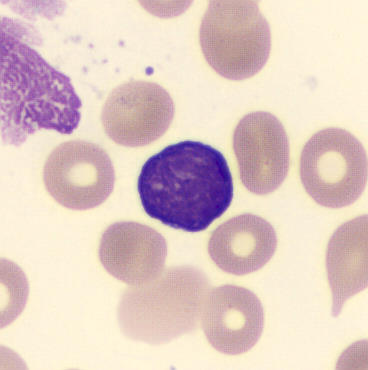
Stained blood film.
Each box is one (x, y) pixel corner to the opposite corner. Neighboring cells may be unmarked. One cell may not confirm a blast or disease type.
Lysed cell: (0, 28) to (79, 144)
Lymphocyte: (135, 136) to (236, 233)